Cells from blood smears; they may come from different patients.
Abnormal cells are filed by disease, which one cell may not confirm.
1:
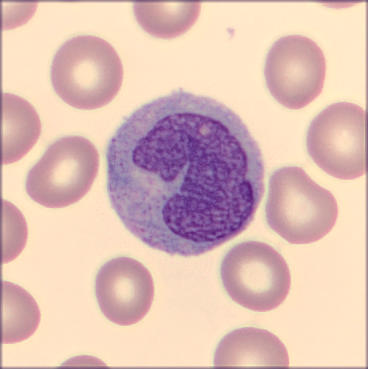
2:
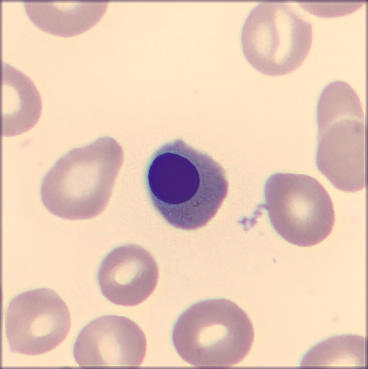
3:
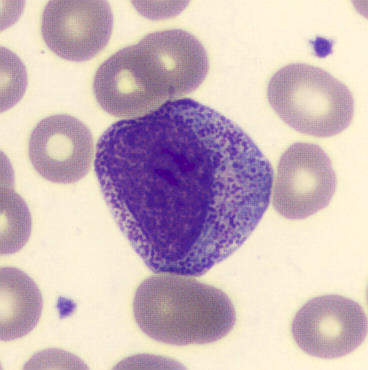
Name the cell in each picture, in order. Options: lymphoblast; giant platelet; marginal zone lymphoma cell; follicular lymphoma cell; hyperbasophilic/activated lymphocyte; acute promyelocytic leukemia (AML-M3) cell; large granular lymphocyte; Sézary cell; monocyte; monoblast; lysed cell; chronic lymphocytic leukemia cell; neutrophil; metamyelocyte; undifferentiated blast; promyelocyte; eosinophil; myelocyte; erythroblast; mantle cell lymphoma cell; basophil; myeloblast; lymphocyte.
1: monocyte
2: erythroblast
3: promyelocyte